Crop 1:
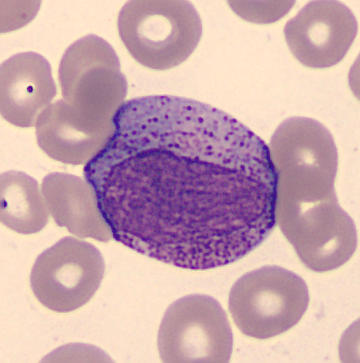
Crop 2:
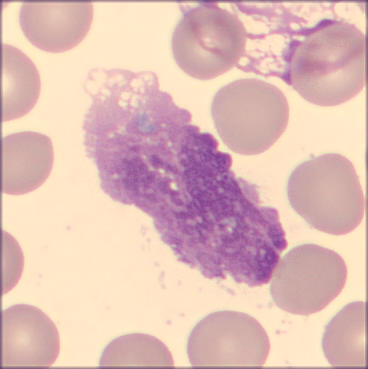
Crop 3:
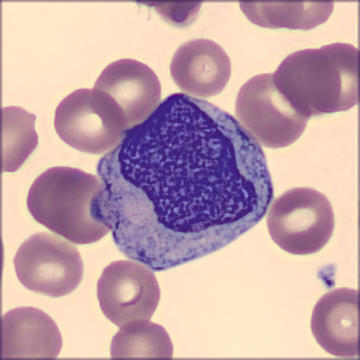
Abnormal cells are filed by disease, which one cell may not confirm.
Stained blood films; one typed cell per picture, not always from one patient.
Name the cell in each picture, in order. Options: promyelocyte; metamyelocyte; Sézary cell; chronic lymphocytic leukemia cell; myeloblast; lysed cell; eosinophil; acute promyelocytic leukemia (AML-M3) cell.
Crop 1: promyelocyte
Crop 2: lysed cell
Crop 3: acute promyelocytic leukemia (AML-M3) cell